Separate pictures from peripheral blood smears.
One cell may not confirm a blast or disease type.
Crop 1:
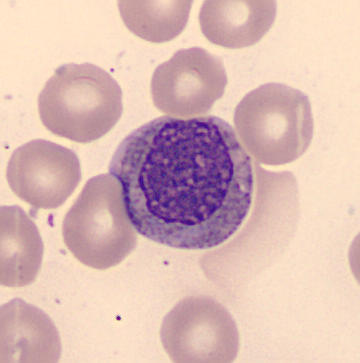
Myelocyte.
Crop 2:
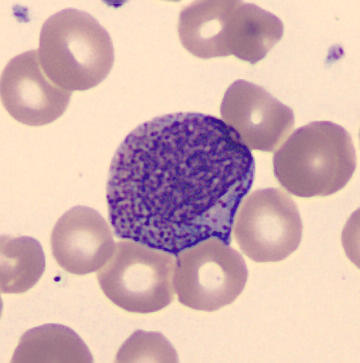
Promyelocyte.
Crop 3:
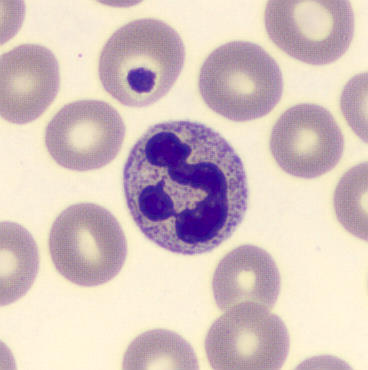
Neutrophil.
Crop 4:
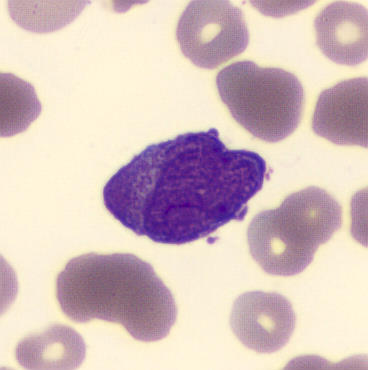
Acute promyelocytic leukemia (AML-M3) cell.
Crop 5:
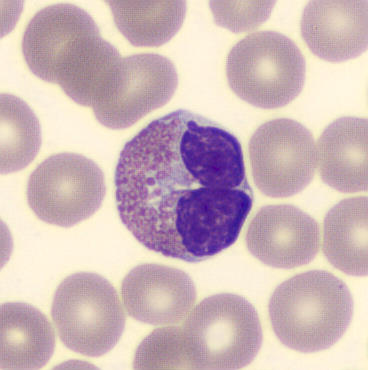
Eosinophil.
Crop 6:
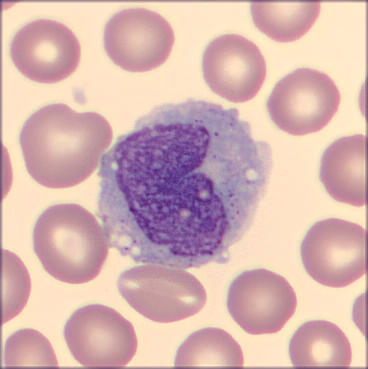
Monocyte.